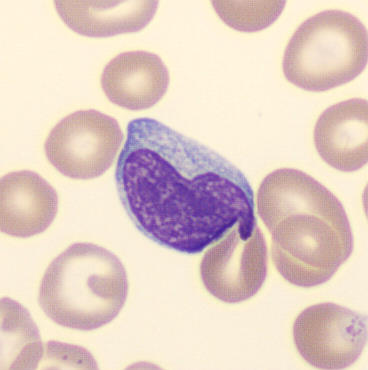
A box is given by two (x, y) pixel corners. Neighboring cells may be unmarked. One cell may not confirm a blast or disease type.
Microscope photo of a blood film.
Hyperbasophilic/activated lymphocyte: (111, 114)-(258, 257)